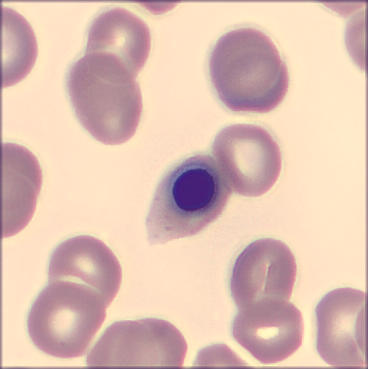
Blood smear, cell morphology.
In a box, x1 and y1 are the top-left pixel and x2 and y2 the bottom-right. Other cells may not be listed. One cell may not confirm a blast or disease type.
Erythroblast: x1=143 y1=150 x2=232 y2=242